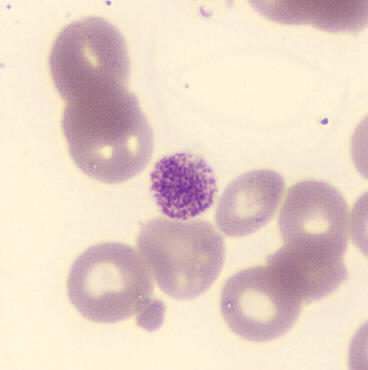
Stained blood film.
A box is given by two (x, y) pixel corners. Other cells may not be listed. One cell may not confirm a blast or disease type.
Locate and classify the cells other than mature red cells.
Giant platelet: (147, 151)-(218, 219)